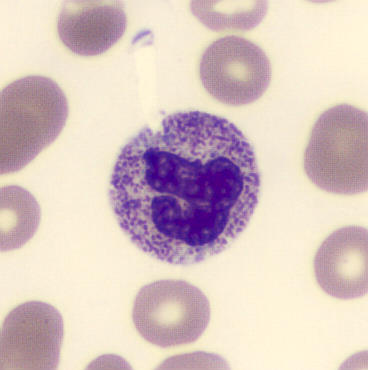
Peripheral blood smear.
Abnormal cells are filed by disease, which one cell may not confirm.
This is a neutrophil.